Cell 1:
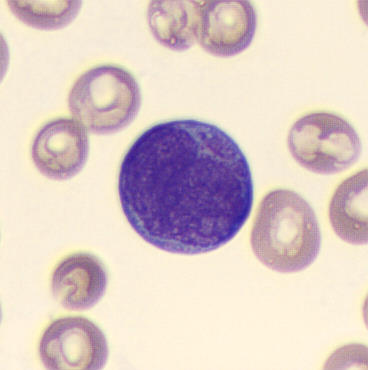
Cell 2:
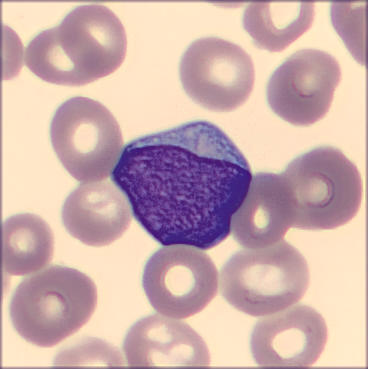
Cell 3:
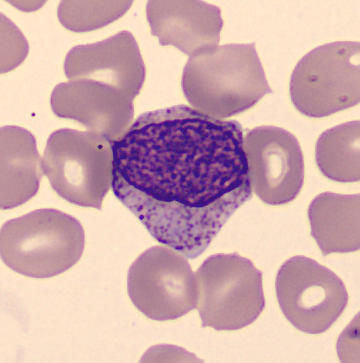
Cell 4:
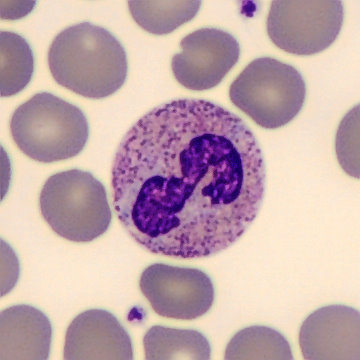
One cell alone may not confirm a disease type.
Stained blood films; one typed cell per picture, not always from one patient.
Cell 1: acute promyelocytic leukemia (AML-M3) cell
Cell 2: undifferentiated blast
Cell 3: myelocyte
Cell 4: neutrophil